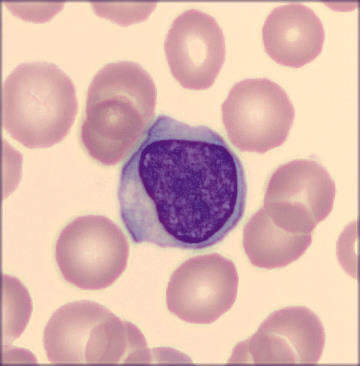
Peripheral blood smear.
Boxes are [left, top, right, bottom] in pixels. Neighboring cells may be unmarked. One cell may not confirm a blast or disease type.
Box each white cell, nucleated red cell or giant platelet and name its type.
Lymphocyte: [116, 116, 248, 252]